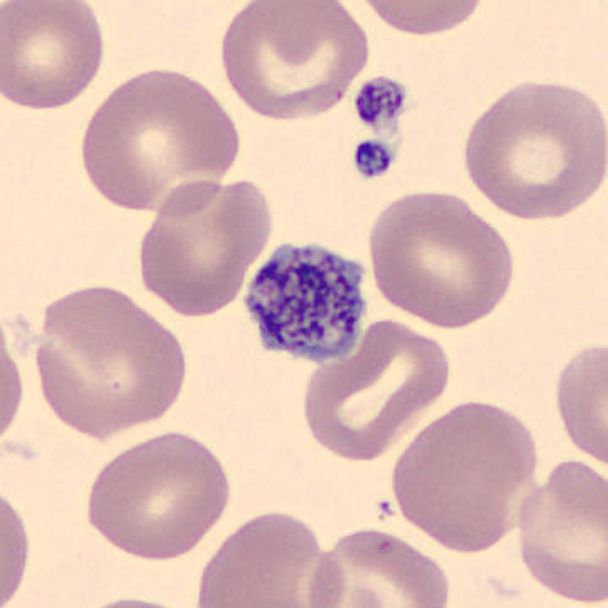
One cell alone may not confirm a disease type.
Stained blood film.
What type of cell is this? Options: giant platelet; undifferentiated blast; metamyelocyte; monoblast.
The cell is a giant platelet.